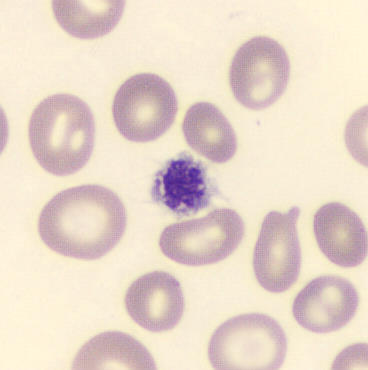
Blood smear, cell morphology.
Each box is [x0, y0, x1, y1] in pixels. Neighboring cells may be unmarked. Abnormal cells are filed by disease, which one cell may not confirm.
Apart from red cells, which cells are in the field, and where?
Giant platelet: [147, 155, 213, 218]